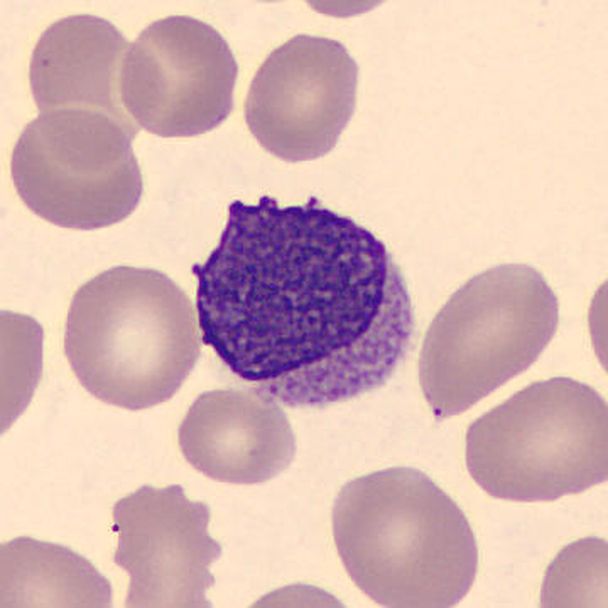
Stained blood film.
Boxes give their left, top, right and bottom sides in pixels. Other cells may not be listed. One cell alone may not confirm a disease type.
Lymphocyte: left=190, top=192, right=417, bottom=410